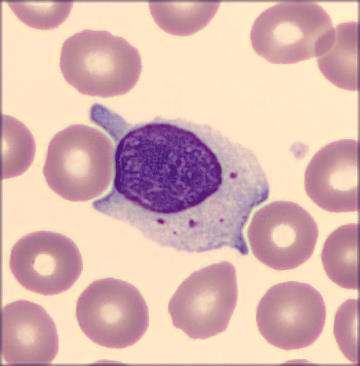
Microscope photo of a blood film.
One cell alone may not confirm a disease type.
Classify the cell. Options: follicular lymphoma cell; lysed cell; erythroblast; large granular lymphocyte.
Large granular lymphocyte.